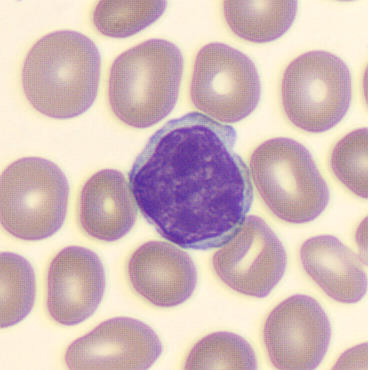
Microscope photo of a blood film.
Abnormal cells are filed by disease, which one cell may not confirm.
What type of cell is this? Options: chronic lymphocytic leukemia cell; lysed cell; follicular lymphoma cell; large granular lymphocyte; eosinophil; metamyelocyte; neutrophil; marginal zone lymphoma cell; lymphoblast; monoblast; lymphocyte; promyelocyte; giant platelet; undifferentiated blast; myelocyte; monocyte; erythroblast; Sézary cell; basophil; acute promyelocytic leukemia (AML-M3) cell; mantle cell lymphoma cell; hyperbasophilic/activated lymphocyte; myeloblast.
Chronic lymphocytic leukemia cell.